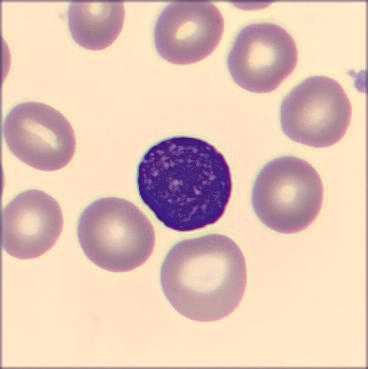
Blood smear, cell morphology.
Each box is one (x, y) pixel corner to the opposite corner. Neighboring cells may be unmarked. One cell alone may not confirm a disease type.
Lymphoblast: (135, 134) to (233, 232)